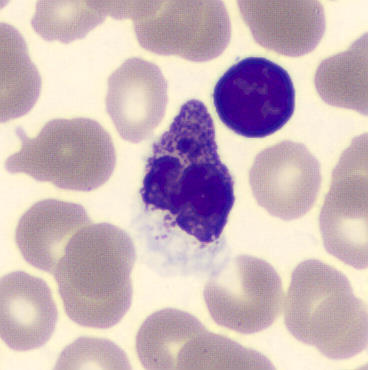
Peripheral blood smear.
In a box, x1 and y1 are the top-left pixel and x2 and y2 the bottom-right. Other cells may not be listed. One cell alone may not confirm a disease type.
Neutrophil: x1=124 y1=106 x2=235 y2=277
Chronic lymphocytic leukemia cell: x1=210 y1=54 x2=296 y2=139